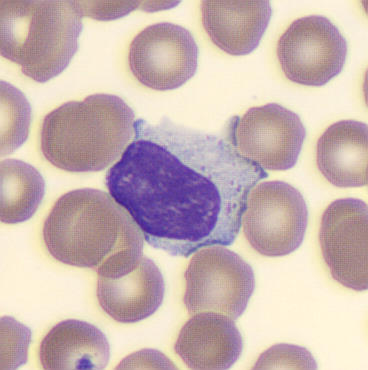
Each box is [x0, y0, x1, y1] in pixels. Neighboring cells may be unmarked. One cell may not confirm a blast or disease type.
Microscope photo of a blood film.
[102, 118, 261, 259]: large granular lymphocyte